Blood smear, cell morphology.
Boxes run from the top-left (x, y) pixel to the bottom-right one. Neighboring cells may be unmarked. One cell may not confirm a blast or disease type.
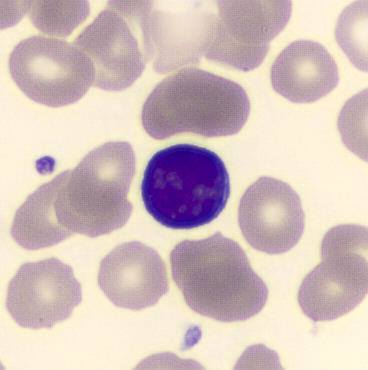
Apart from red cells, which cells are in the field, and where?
Chronic lymphocytic leukemia cell: (138, 139) to (234, 232)